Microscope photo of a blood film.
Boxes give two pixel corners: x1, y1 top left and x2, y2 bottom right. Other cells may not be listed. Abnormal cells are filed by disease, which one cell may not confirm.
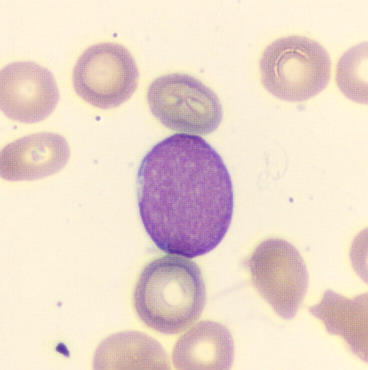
Lymphoblast: x1=133 y1=130 x2=239 y2=261